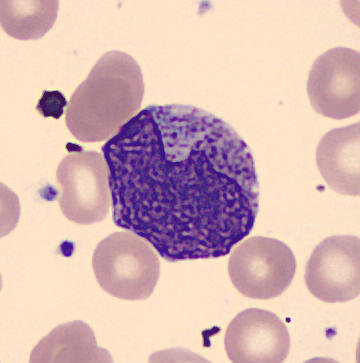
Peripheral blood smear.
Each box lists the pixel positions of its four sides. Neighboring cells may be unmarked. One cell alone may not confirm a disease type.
Myelocyte: left=101, top=103, right=262, bottom=263